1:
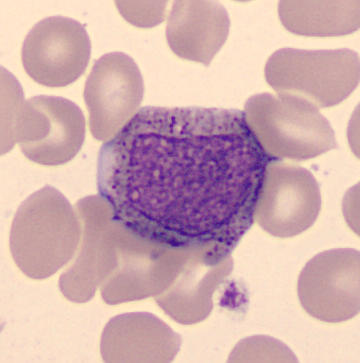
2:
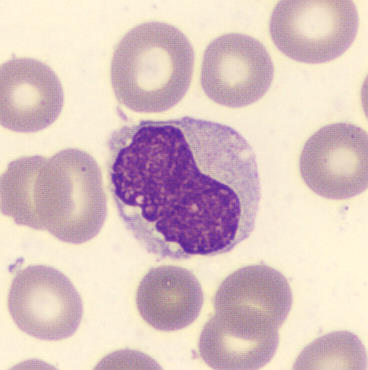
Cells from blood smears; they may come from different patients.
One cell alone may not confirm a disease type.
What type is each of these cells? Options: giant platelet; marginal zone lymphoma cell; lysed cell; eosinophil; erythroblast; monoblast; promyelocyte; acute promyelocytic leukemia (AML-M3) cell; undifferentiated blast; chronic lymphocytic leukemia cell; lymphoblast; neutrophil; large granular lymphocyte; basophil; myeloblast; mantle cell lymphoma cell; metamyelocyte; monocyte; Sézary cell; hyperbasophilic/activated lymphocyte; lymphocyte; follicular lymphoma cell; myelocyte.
1: myelocyte
2: monocyte